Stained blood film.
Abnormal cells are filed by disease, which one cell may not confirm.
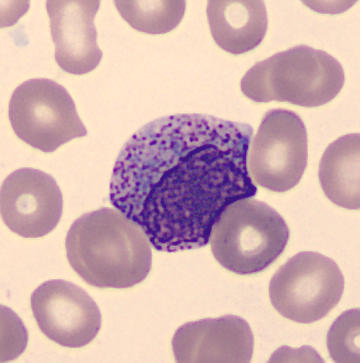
Metamyelocyte.